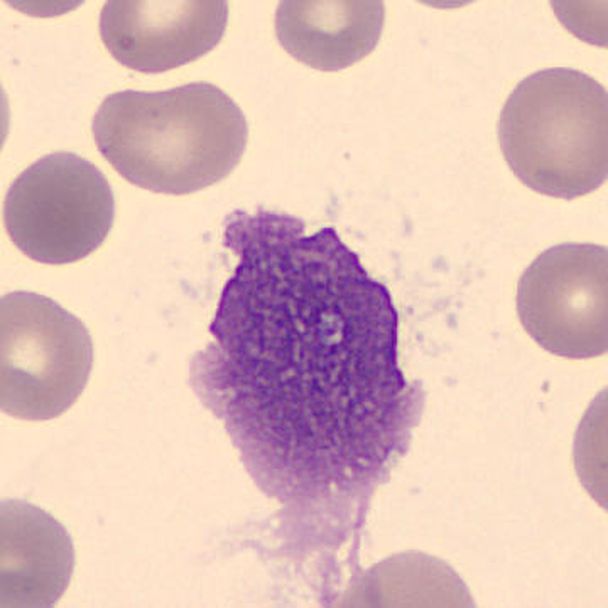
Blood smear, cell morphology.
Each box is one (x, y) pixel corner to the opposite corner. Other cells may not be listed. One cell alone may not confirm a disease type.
Lysed cell: (188, 206) to (425, 531)